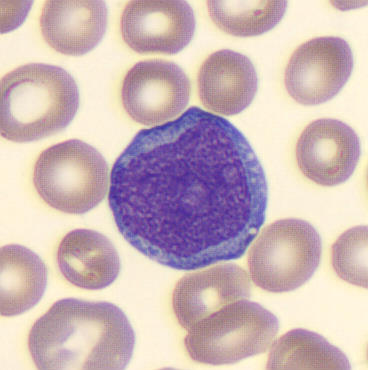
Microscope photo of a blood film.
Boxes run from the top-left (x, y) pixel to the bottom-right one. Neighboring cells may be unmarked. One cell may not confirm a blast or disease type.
Myeloblast: (104, 104) to (274, 274)